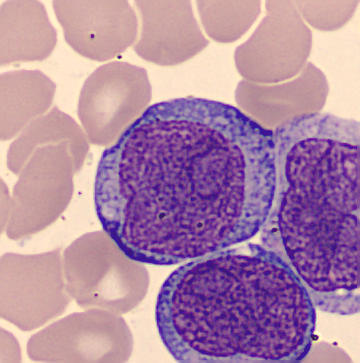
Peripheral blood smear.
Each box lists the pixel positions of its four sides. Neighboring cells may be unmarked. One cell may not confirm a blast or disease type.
Monoblast: left=95, top=97, right=354, bottom=340
Monoblast: left=151, top=244, right=321, bottom=361